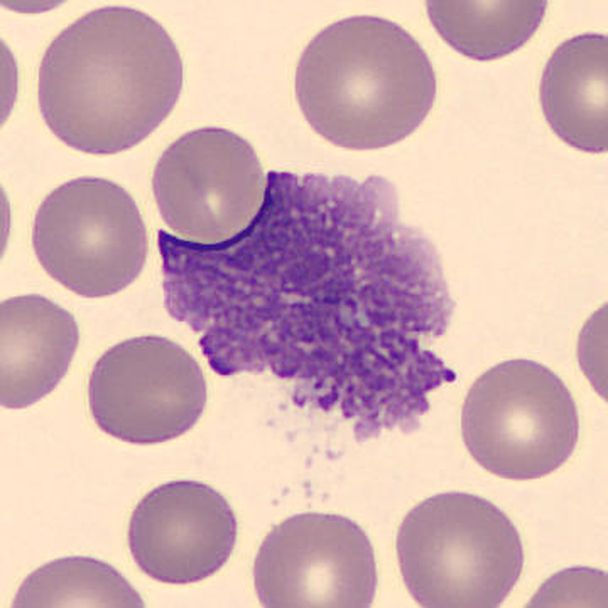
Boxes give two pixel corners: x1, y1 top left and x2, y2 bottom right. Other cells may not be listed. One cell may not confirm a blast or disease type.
Microscope photo of a blood film.
x1=157 y1=171 x2=457 y2=448: lysed cell